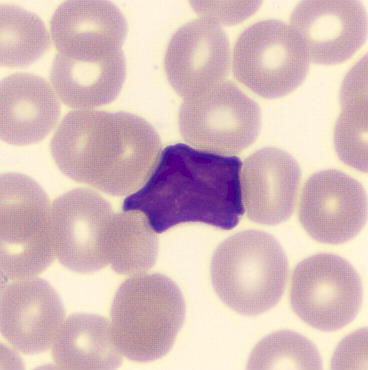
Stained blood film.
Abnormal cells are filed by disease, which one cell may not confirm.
Follicular lymphoma cell.